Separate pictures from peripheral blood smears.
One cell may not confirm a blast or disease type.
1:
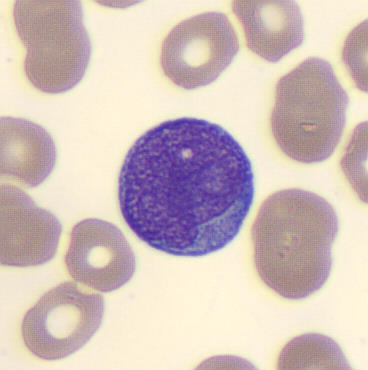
Myeloblast.
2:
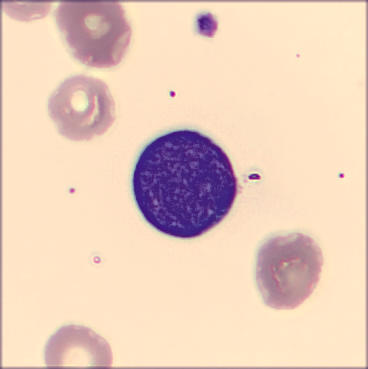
Lymphoblast.
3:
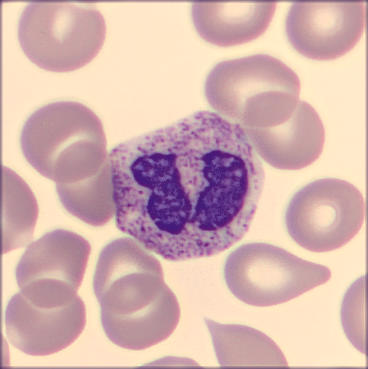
Neutrophil.
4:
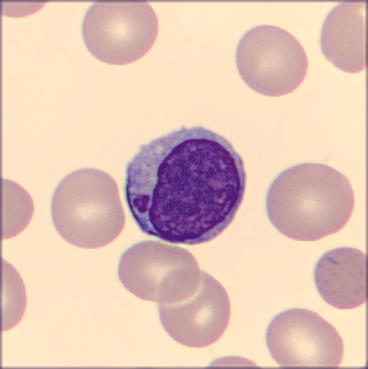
Chronic lymphocytic leukemia cell.
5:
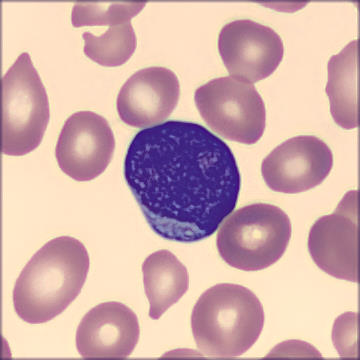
Undifferentiated blast.
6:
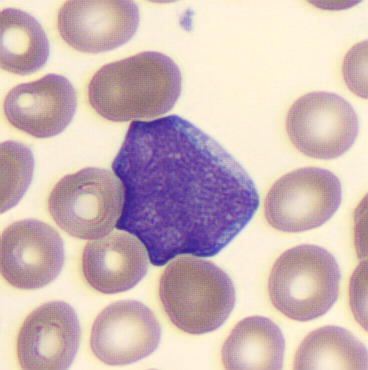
Myeloblast.
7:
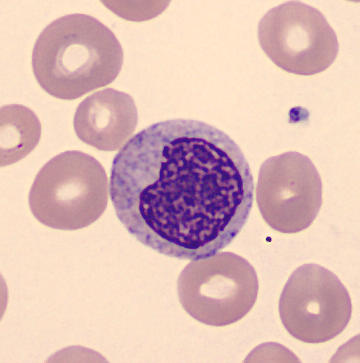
Metamyelocyte.
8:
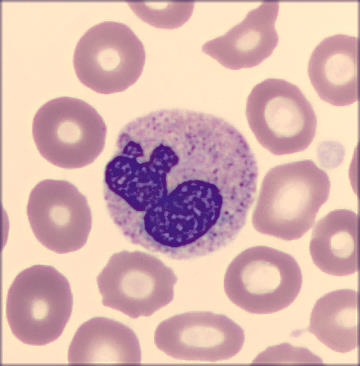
Neutrophil.